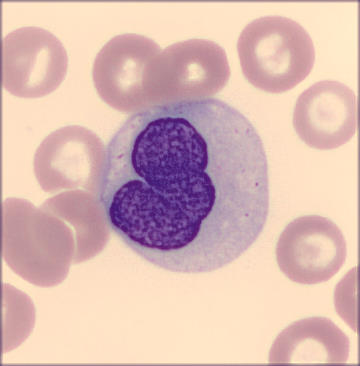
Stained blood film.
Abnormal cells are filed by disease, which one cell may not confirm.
The cell is a monocyte.